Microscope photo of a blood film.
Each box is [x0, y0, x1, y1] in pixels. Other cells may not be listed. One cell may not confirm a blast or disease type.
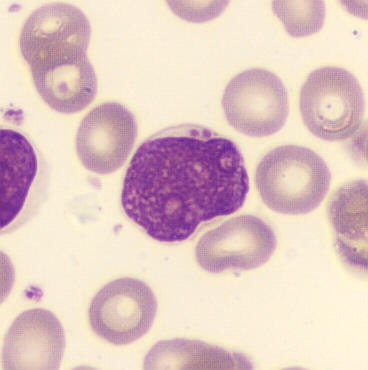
[120, 119, 248, 246]: lymphoblast